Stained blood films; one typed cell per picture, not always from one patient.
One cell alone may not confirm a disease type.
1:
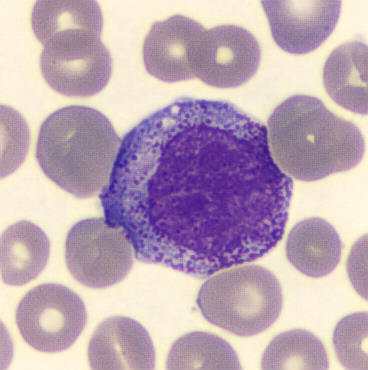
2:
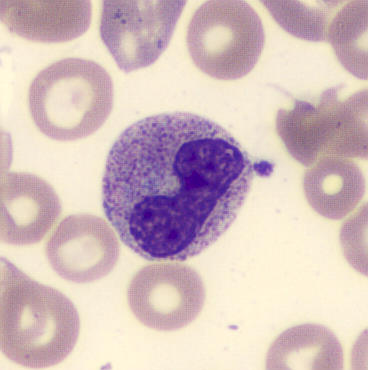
1: promyelocyte
2: metamyelocyte